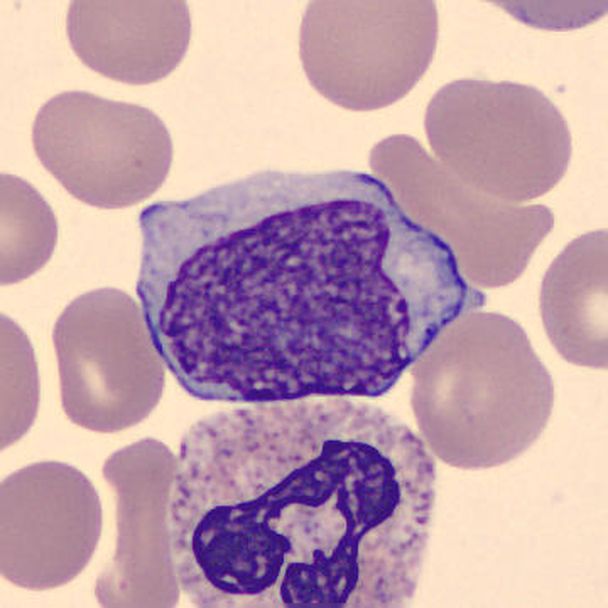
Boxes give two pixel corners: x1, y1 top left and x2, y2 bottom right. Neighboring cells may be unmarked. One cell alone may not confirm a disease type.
Blood smear, cell morphology.
Hyperbasophilic/activated lymphocyte: x1=109 y1=142 x2=485 y2=394
Neutrophil: x1=165 y1=395 x2=442 y2=608